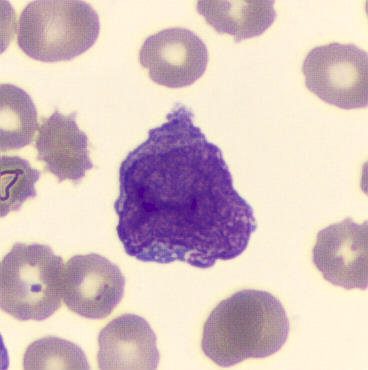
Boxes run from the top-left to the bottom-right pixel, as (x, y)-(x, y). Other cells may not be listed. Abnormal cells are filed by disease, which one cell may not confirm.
Blood smear, cell morphology.
Acute promyelocytic leukemia (AML-M3) cell: (112, 106)-(257, 270)